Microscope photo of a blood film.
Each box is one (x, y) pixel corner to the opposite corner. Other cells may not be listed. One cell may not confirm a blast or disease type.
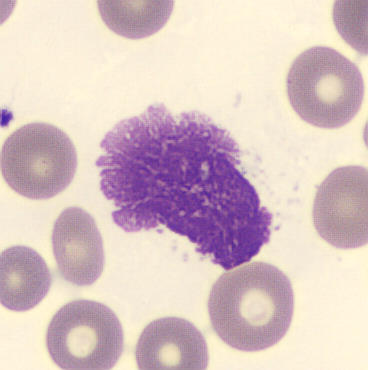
(92, 103) to (272, 270): lysed cell